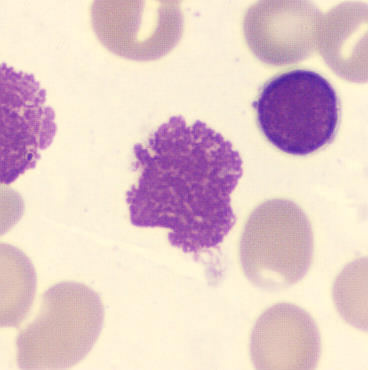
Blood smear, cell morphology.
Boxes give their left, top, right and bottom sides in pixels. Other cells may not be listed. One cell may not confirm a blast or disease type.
Lysed cell: left=125, top=112, right=243, bottom=278
Chronic lymphocytic leukemia cell: left=239, top=58, right=336, bottom=150